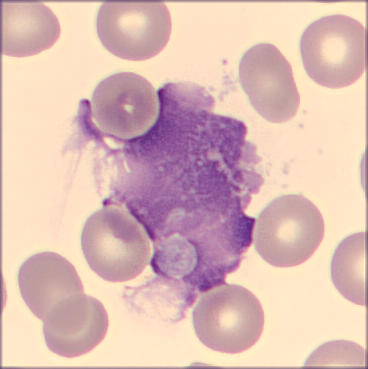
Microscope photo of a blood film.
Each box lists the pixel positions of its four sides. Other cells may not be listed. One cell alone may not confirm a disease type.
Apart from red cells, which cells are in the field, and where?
Lysed cell: left=103, top=84, right=262, bottom=309